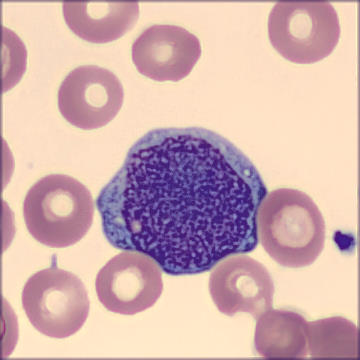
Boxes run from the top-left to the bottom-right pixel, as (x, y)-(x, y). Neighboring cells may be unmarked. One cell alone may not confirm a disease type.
Microscope photo of a blood film.
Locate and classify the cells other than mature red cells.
Undifferentiated blast: (95, 122)-(265, 278)